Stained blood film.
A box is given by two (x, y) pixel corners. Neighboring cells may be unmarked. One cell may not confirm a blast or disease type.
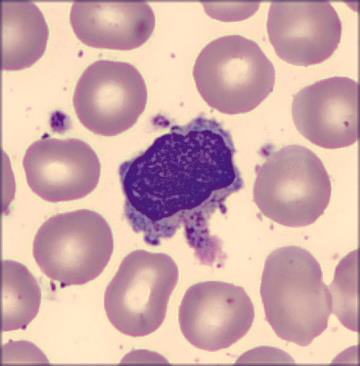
Large granular lymphocyte: (118, 111)-(241, 246)